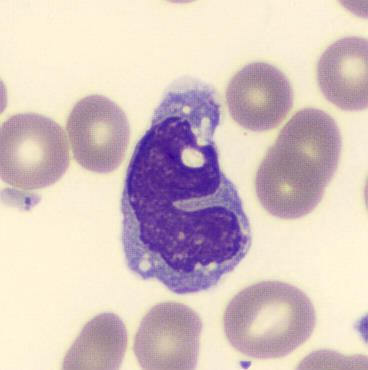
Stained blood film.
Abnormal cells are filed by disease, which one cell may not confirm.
The cell is a monocyte.